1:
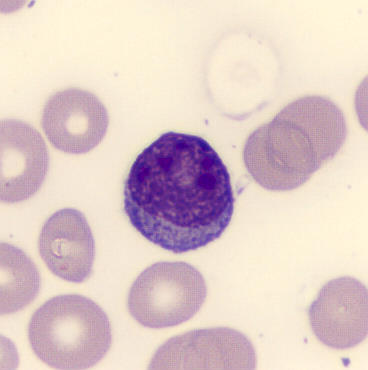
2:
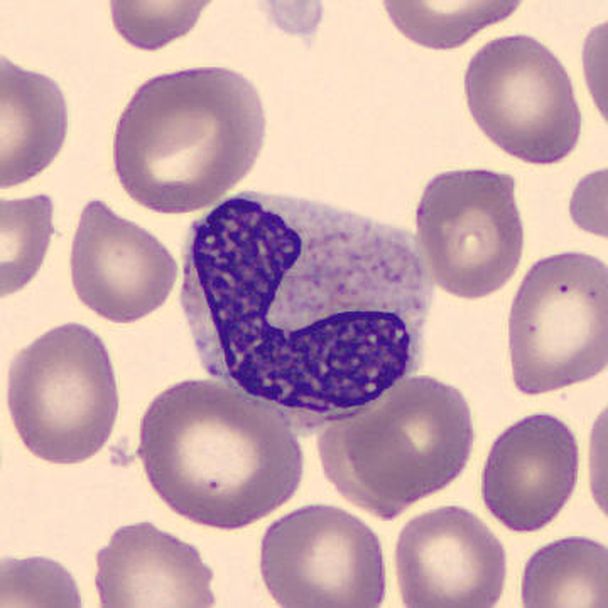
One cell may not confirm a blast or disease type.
Stained blood films; one typed cell per picture, not always from one patient.
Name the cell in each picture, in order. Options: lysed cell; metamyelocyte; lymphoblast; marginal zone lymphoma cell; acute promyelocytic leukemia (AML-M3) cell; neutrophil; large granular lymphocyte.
1: lymphoblast
2: metamyelocyte